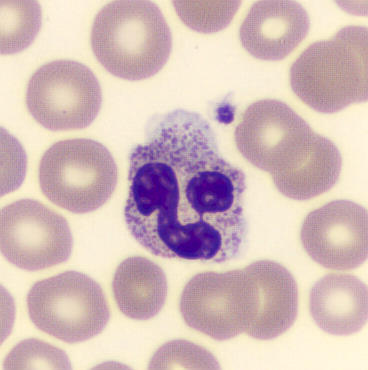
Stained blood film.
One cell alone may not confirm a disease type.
Neutrophil.